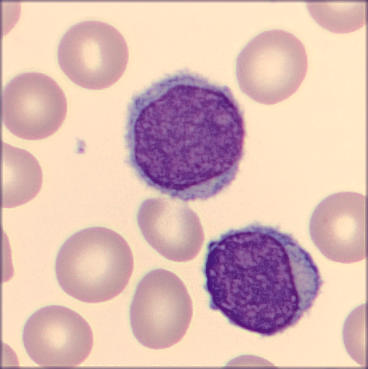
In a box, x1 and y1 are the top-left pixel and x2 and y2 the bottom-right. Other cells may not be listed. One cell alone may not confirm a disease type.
Stained blood film.
Marginal zone lymphoma cell: x1=123 y1=68 x2=247 y2=203
Marginal zone lymphoma cell: x1=201 y1=220 x2=322 y2=337